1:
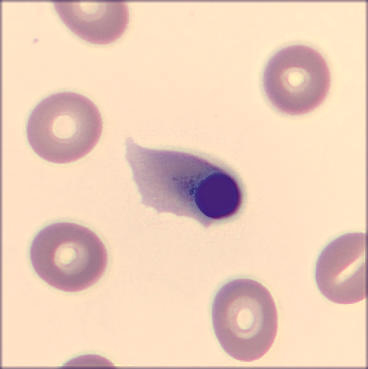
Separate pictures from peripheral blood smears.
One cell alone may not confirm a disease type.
Erythroblast.
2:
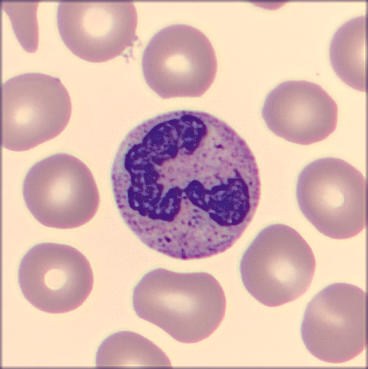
Neutrophil.